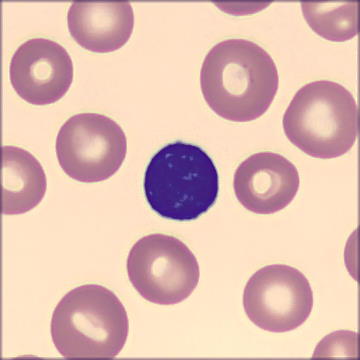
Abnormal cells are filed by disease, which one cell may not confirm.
Peripheral blood smear.
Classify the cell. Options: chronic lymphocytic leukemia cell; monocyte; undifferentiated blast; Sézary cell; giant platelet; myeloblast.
Chronic lymphocytic leukemia cell.